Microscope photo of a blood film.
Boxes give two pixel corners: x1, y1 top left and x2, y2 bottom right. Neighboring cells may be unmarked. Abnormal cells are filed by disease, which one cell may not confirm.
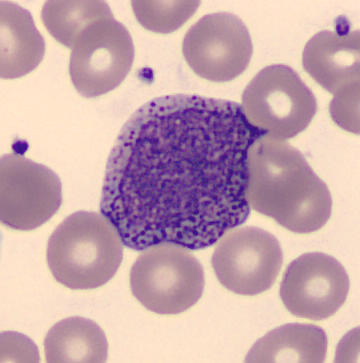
Promyelocyte: x1=97 y1=93 x2=257 y2=253